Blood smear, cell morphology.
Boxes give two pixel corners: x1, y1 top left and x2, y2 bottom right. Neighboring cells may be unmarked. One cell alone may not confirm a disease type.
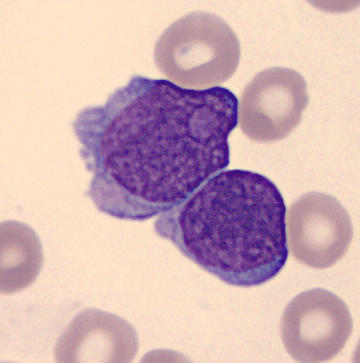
Lymphoblast: x1=73 y1=74 x2=237 y2=221
Lymphoblast: x1=159 y1=167 x2=289 y2=289